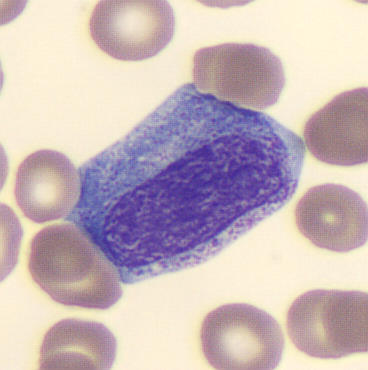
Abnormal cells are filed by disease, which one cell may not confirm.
Peripheral blood smear.
Classified as a promyelocyte.